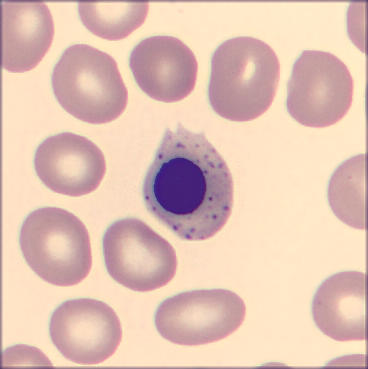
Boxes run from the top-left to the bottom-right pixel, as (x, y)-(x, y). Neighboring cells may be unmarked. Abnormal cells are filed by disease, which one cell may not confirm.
Stained blood film.
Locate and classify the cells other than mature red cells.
Erythroblast: (142, 127)-(233, 240)